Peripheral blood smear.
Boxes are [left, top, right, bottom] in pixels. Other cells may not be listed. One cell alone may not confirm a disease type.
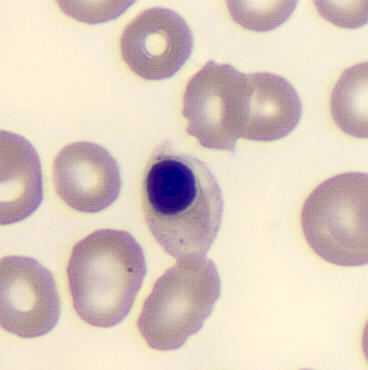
[138, 150, 228, 261]: erythroblast